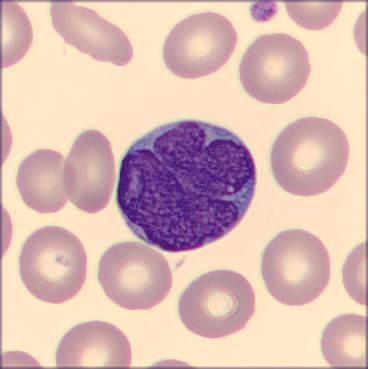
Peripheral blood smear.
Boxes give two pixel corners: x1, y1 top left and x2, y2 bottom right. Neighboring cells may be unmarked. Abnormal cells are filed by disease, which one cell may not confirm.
x1=114 y1=117 x2=258 y2=256: lymphoblast